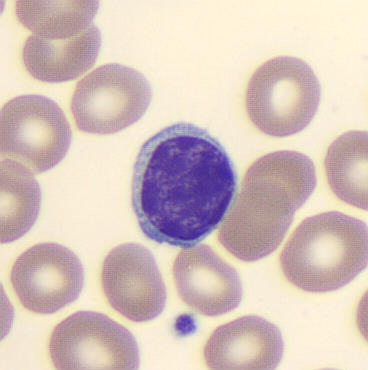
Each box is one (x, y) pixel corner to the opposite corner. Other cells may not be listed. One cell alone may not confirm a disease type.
Blood smear, cell morphology.
Chronic lymphocytic leukemia cell: (129, 118) to (239, 247)